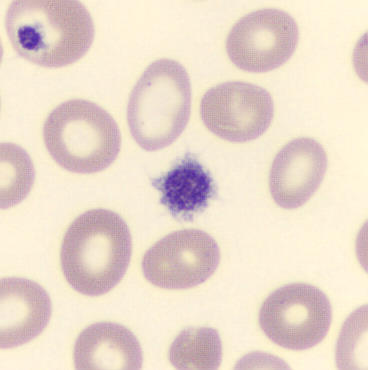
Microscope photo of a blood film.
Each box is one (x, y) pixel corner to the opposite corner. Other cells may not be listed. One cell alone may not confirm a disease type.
Giant platelet: (146, 142) to (221, 229)